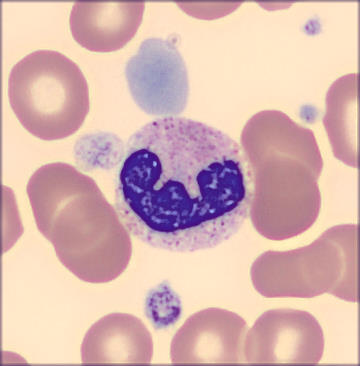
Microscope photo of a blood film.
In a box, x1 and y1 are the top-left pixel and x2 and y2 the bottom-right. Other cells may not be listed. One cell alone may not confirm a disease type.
x1=116 y1=115 x2=250 y2=256: neutrophil